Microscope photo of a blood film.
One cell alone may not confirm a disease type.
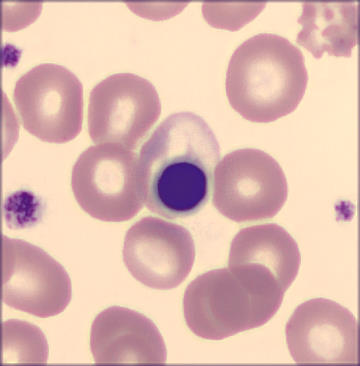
This is an erythroblast.